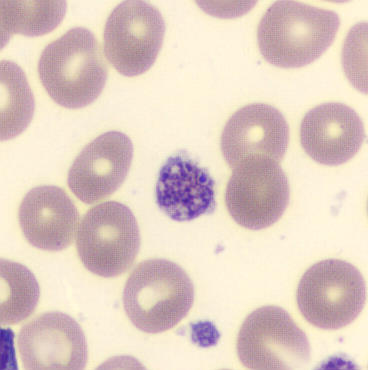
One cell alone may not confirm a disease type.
Microscope photo of a blood film.
Giant platelet.